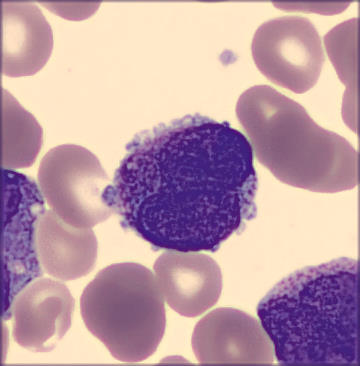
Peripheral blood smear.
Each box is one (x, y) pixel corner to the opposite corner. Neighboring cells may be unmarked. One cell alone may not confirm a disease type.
(104, 110) to (258, 254): acute promyelocytic leukemia (AML-M3) cell